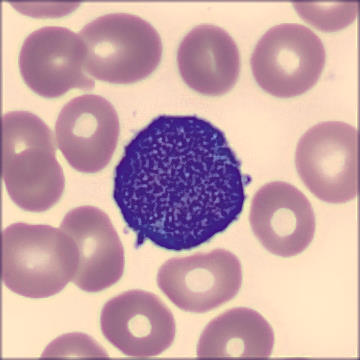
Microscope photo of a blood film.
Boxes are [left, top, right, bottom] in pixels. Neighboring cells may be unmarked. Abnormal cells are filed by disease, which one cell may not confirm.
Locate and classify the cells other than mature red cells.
Acute promyelocytic leukemia (AML-M3) cell: [109, 114, 246, 253]